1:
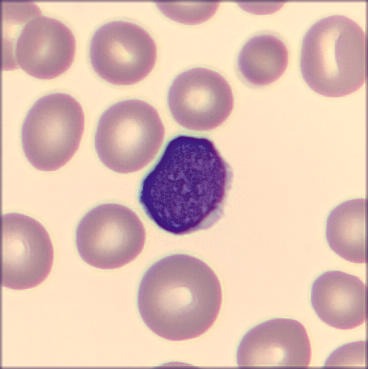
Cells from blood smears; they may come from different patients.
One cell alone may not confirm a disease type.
Lymphocyte.
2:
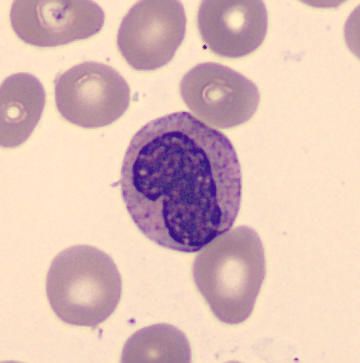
Metamyelocyte.
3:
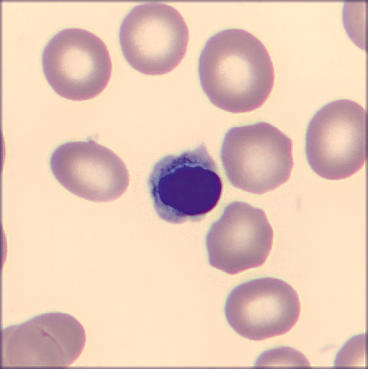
Erythroblast.
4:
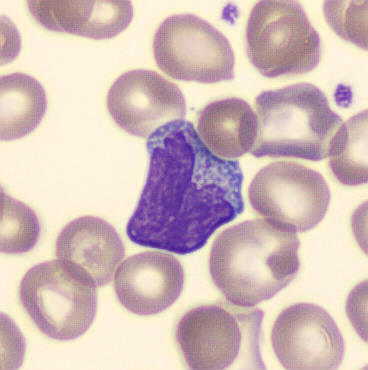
Hyperbasophilic/activated lymphocyte.
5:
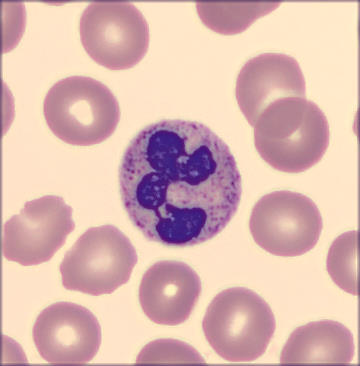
Neutrophil.
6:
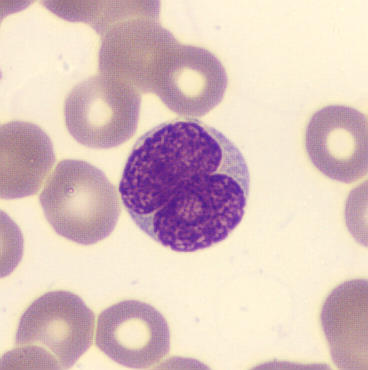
Myeloblast.